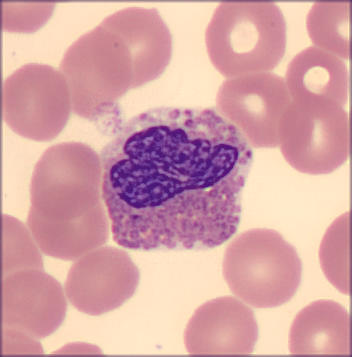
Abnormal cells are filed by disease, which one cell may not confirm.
Stained blood film.
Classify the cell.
This is an eosinophil.